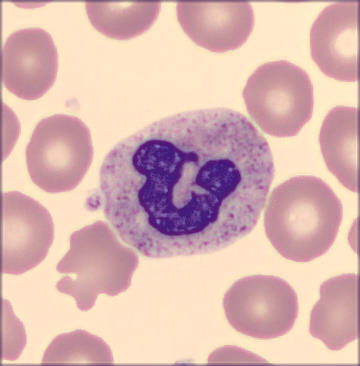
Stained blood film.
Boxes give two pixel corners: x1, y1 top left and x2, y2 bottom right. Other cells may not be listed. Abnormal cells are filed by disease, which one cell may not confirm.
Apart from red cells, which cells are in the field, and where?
Neutrophil: x1=99 y1=105 x2=274 y2=259